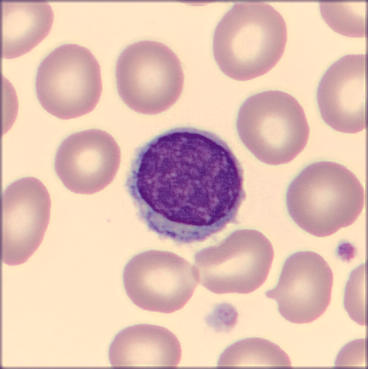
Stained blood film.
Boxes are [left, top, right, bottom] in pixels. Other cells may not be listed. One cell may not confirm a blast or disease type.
[126, 125, 244, 244]: lymphocyte